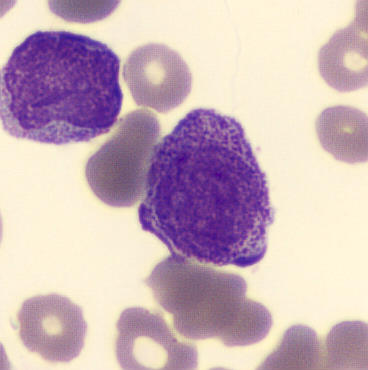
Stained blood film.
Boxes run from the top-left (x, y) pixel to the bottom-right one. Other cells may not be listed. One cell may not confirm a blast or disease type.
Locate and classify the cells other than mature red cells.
Acute promyelocytic leukemia (AML-M3) cell: (0, 27) to (124, 146)
Acute promyelocytic leukemia (AML-M3) cell: (137, 106) to (278, 269)